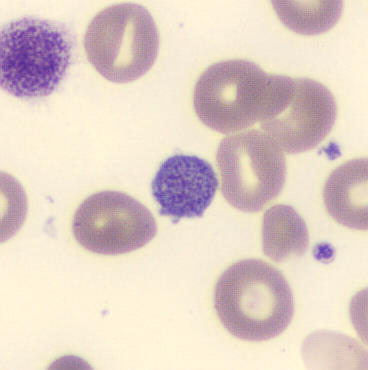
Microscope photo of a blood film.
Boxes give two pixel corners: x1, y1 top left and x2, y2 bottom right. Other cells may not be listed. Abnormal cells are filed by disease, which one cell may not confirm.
x1=0 y1=14 x2=75 y2=102: giant platelet
x1=150 y1=154 x2=219 y2=221: giant platelet